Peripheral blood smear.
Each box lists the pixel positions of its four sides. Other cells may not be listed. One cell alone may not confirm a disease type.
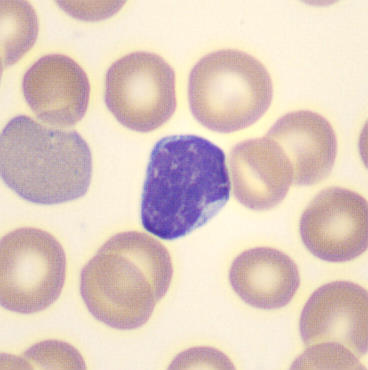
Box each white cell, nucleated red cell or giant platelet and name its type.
Chronic lymphocytic leukemia cell: left=135, top=131, right=233, bottom=242